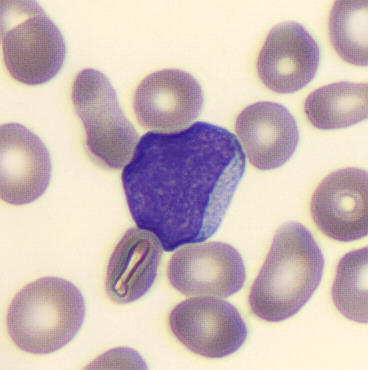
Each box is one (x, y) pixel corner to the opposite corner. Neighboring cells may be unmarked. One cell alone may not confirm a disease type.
Stained blood film.
(120, 117) to (251, 254): undifferentiated blast